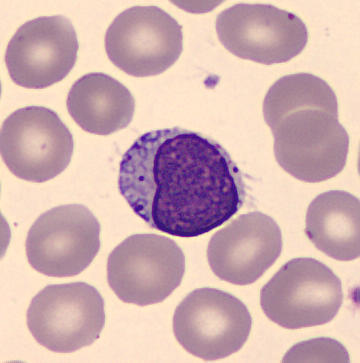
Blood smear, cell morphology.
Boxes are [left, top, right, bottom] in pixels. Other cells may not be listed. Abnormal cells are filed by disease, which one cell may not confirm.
Large granular lymphocyte: [117, 124, 245, 238]